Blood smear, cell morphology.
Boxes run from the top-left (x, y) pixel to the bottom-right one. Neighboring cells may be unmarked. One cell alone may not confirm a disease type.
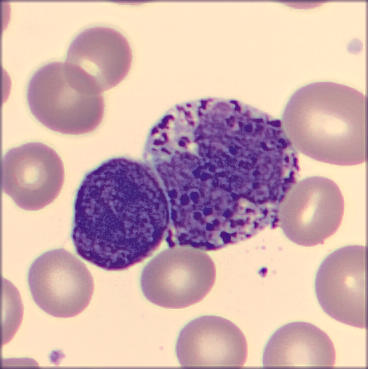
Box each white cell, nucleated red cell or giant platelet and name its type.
Undifferentiated blast: (47, 147) to (151, 280)
Basophil: (139, 96) to (298, 251)